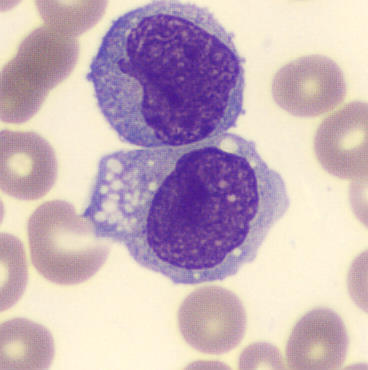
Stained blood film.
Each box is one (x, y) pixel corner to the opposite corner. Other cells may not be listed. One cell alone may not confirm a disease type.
Monocyte: (82, 128) to (286, 287)
Monocyte: (86, 0) to (255, 144)